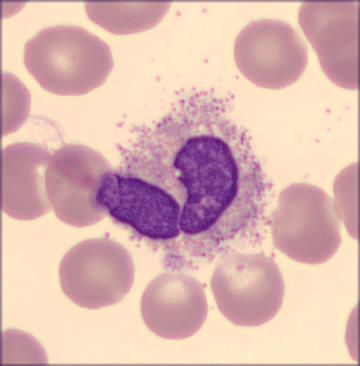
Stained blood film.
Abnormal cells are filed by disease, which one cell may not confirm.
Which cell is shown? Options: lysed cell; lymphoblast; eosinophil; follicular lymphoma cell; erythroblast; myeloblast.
The cell is a lysed cell.